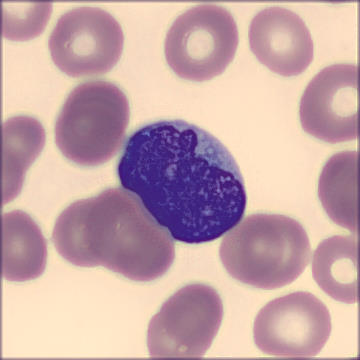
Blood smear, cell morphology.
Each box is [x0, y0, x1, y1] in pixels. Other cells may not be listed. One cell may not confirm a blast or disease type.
Undifferentiated blast: [116, 116, 249, 244]